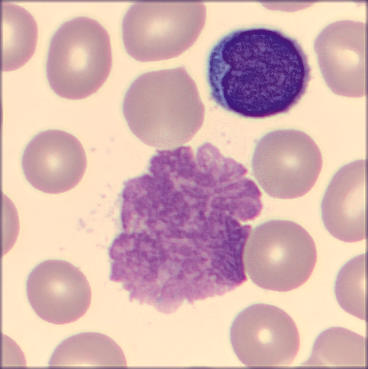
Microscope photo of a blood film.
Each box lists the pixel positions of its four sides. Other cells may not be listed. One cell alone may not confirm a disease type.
Lysed cell: left=105, top=142, right=262, bottom=311
Marginal zone lymphoma cell: left=209, top=12, right=308, bottom=118